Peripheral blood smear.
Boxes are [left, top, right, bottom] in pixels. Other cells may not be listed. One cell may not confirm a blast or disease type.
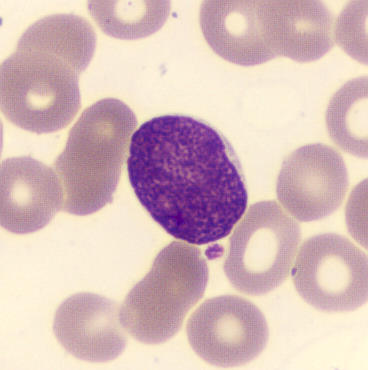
Myeloblast: [126, 110, 248, 244]